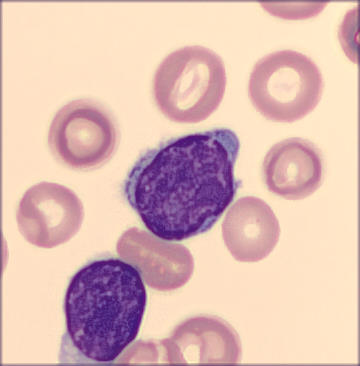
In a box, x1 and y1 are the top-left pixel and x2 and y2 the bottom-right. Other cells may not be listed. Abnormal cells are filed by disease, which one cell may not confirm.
Peripheral blood smear.
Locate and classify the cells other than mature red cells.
Chronic lymphocytic leukemia cell: x1=54 y1=258 x2=168 y2=366
Chronic lymphocytic leukemia cell: x1=123 y1=127 x2=240 y2=241